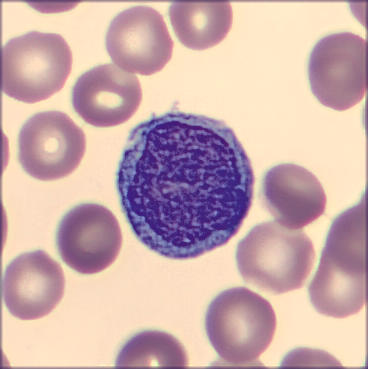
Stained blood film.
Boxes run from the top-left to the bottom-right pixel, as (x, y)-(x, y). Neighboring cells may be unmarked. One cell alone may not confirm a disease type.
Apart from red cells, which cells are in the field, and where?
Monocyte: (114, 107)-(255, 259)